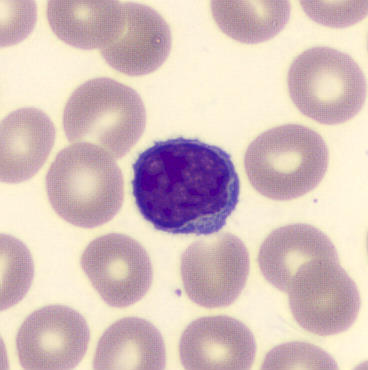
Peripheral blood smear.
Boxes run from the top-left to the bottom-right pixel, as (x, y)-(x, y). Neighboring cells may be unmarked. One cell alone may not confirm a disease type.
Lymphocyte: (129, 133)-(242, 237)